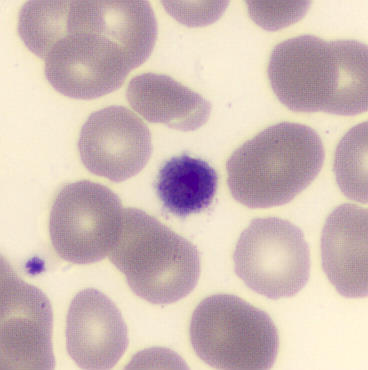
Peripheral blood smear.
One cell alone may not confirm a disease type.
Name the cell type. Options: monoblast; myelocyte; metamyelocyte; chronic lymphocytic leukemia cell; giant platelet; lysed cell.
Giant platelet.